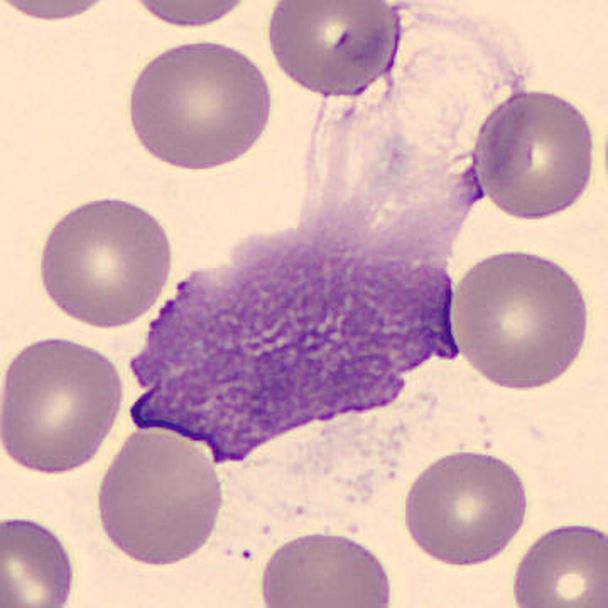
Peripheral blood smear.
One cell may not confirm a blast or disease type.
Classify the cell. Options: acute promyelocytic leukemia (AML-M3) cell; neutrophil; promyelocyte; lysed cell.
Lysed cell.